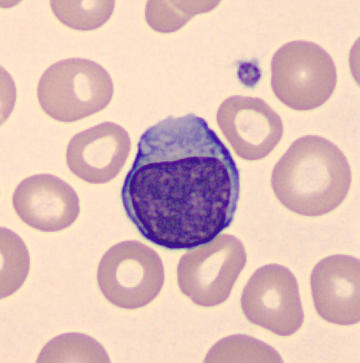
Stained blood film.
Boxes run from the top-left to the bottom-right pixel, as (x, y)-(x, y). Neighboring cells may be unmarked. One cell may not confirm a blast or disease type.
Hyperbasophilic/activated lymphocyte: (120, 115)-(242, 251)